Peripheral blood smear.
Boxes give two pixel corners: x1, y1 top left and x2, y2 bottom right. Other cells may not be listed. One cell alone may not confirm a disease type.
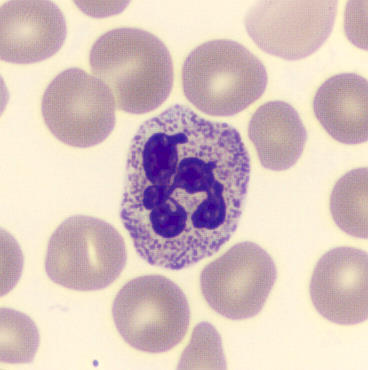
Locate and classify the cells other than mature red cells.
Neutrophil: x1=117 y1=104 x2=254 y2=270